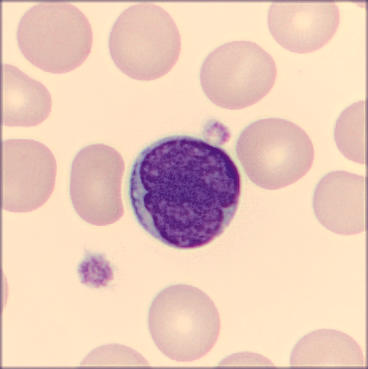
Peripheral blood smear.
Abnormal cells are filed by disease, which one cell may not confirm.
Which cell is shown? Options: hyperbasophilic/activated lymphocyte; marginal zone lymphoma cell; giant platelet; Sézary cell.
Sézary cell.